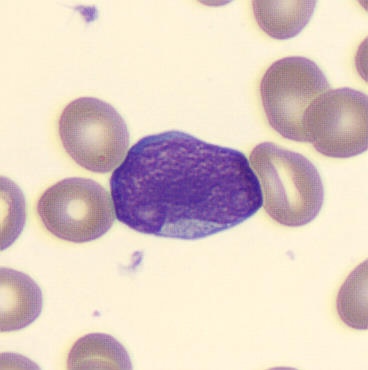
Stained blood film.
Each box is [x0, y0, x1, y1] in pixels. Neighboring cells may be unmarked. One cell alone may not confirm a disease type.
Lymphoblast: [107, 126, 264, 241]